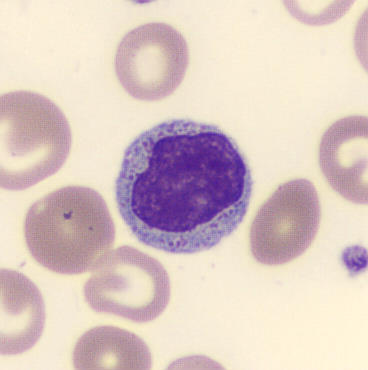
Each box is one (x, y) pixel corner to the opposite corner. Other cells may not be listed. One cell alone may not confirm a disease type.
Peripheral blood smear.
(111, 116) to (254, 258): large granular lymphocyte